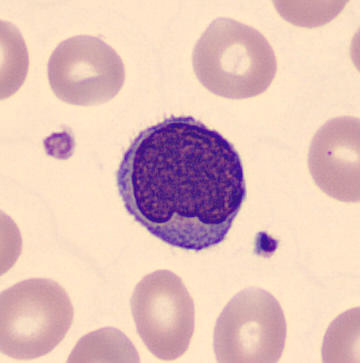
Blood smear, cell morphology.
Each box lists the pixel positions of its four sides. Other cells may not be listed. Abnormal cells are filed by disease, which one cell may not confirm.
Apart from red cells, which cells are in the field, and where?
Marginal zone lymphoma cell: left=115, top=114, right=248, bottom=254